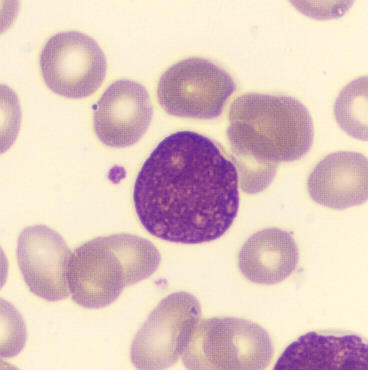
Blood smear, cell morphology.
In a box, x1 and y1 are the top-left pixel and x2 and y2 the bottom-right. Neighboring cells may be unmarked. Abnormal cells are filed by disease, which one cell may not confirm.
x1=131 y1=127 x2=241 y2=247: lymphoblast